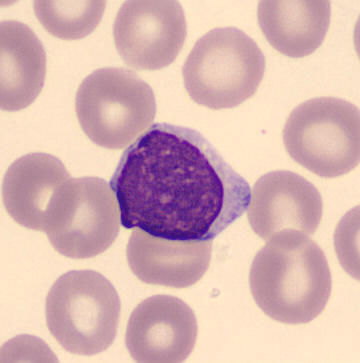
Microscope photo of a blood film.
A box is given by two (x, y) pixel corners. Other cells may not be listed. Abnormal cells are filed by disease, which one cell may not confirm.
(110, 121)-(248, 244): chronic lymphocytic leukemia cell